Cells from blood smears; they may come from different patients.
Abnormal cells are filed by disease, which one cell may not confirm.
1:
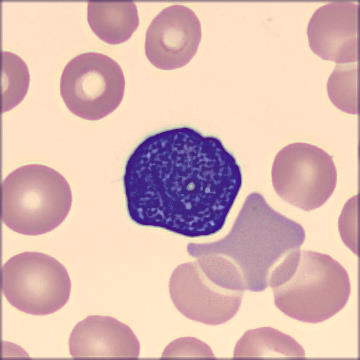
Lymphoblast.
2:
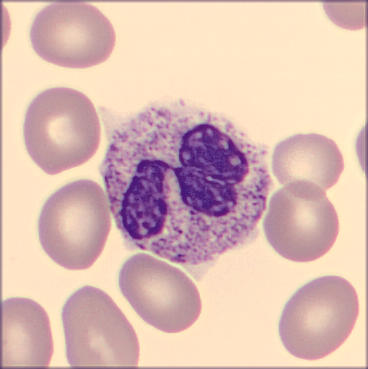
Neutrophil.
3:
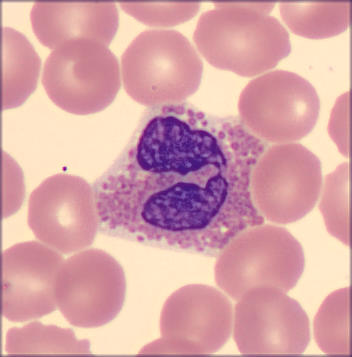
Eosinophil.
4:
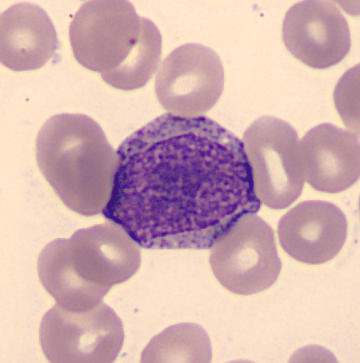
Myelocyte.